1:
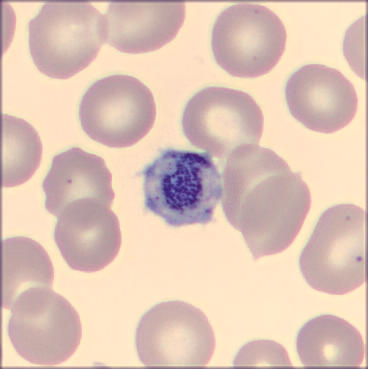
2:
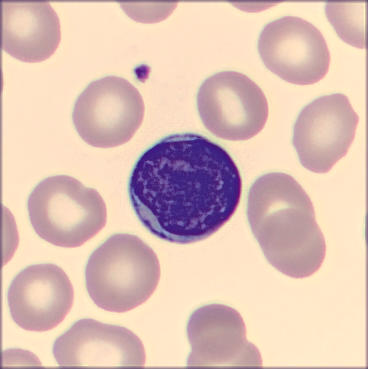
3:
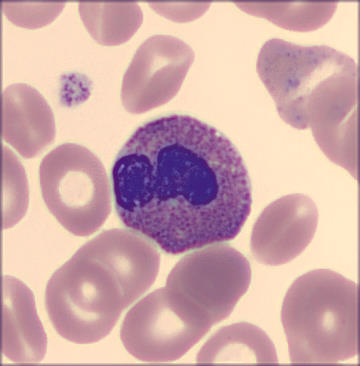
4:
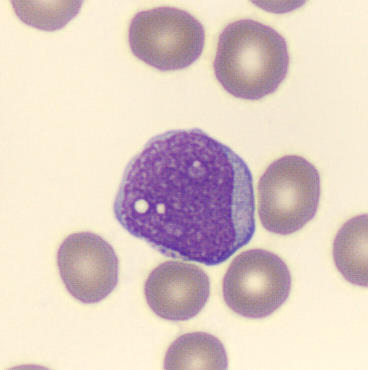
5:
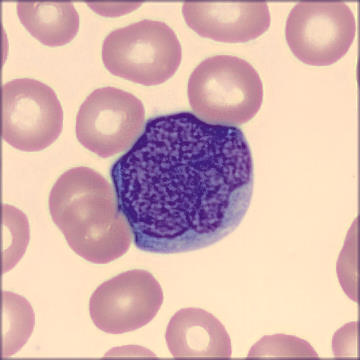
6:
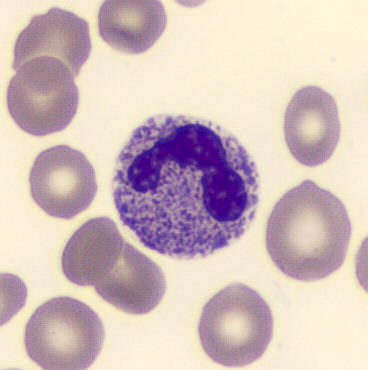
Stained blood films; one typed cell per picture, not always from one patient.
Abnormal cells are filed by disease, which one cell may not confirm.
1: giant platelet
2: chronic lymphocytic leukemia cell
3: eosinophil
4: undifferentiated blast
5: undifferentiated blast
6: neutrophil